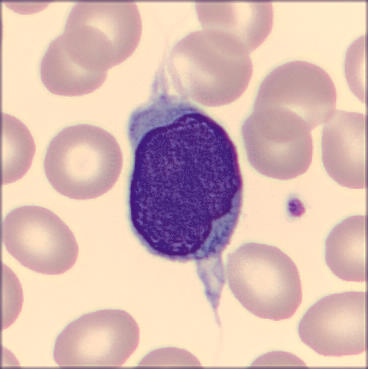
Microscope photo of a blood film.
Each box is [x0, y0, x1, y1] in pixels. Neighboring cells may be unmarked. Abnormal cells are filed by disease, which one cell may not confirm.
Sézary cell: [124, 98, 244, 262]